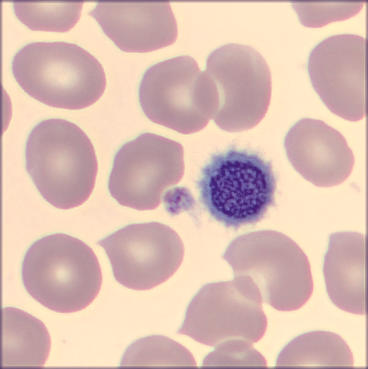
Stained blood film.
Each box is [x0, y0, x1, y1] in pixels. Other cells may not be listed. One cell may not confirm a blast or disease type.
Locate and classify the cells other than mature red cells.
Giant platelet: [197, 147, 278, 228]